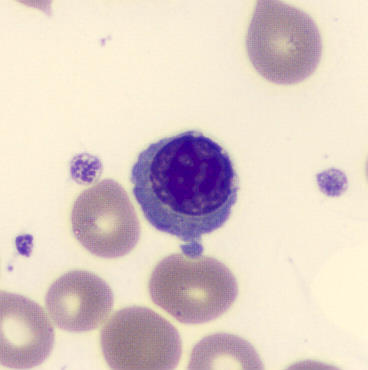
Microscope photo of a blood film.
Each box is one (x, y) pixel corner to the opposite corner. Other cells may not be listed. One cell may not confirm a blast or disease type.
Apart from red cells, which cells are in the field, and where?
Erythroblast: (130, 126) to (241, 239)